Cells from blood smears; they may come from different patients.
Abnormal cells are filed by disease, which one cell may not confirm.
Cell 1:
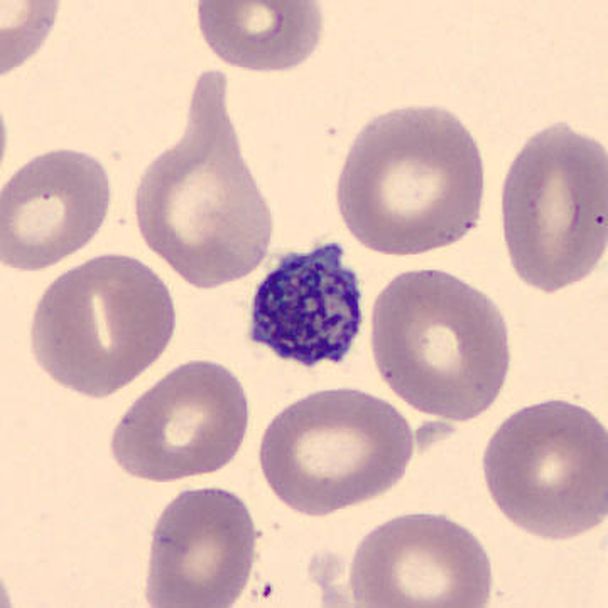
Giant platelet.
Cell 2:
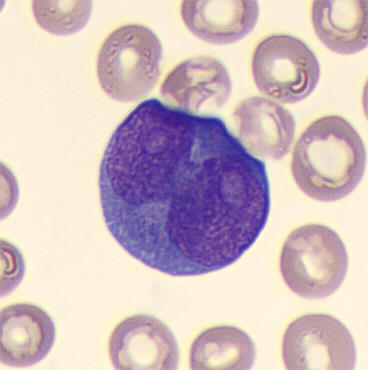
Acute promyelocytic leukemia (AML-M3) cell.
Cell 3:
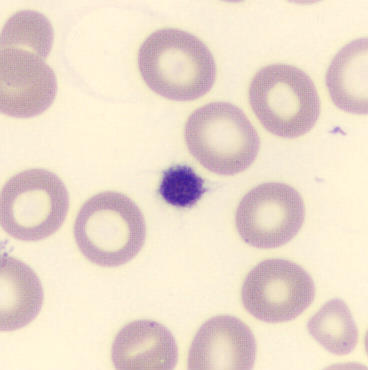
Giant platelet.